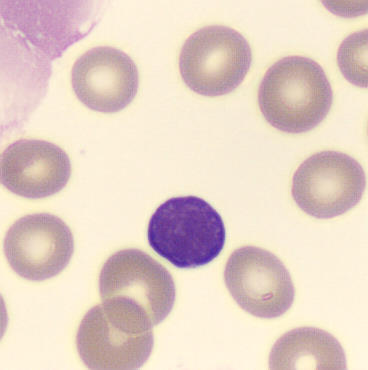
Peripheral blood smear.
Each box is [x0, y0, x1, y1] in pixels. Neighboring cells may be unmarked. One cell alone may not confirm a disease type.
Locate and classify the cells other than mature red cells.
Follicular lymphoma cell: [145, 193, 227, 270]